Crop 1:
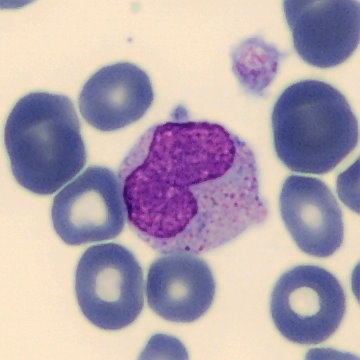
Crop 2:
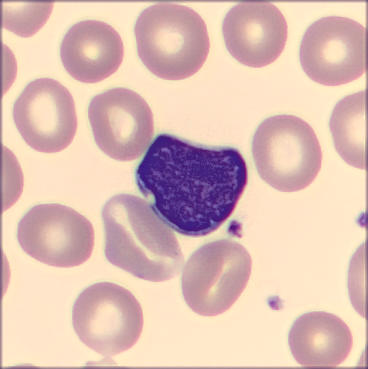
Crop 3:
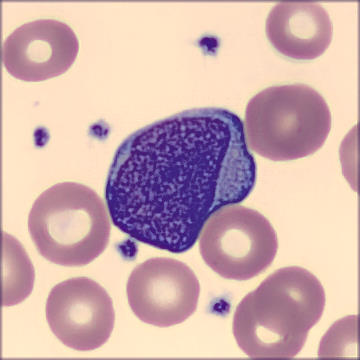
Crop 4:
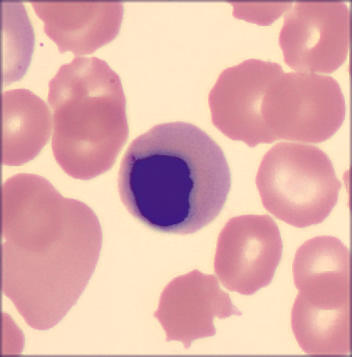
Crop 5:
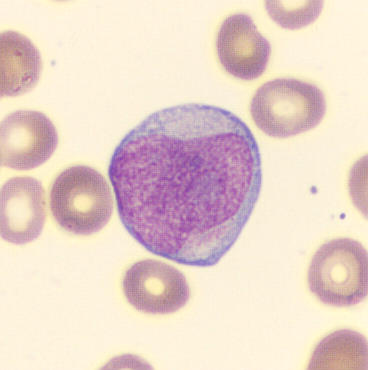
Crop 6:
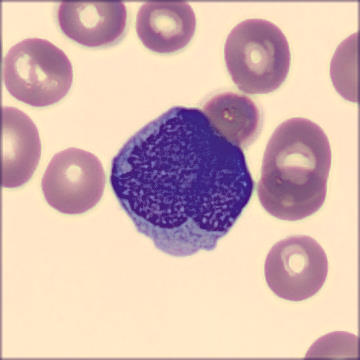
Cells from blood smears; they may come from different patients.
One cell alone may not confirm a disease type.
Crop 1: metamyelocyte
Crop 2: chronic lymphocytic leukemia cell
Crop 3: myeloblast
Crop 4: erythroblast
Crop 5: acute promyelocytic leukemia (AML-M3) cell
Crop 6: acute promyelocytic leukemia (AML-M3) cell